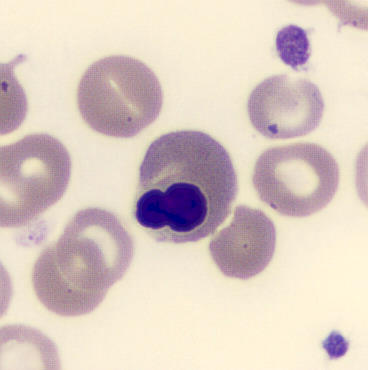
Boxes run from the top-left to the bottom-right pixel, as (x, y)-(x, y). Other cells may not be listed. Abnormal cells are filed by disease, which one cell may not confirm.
Microscope photo of a blood film.
(133, 126)-(238, 245): erythroblast